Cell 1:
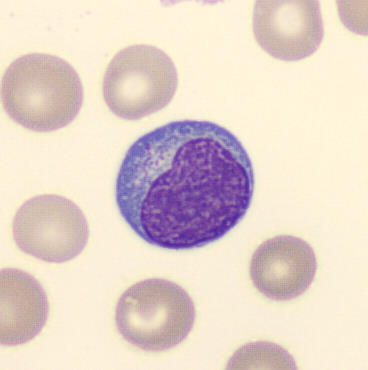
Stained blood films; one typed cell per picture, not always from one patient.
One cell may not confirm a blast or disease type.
Hyperbasophilic/activated lymphocyte.
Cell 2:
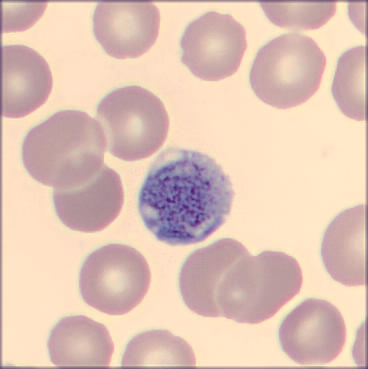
Giant platelet.
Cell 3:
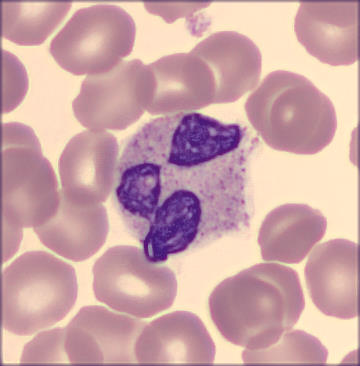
Neutrophil.
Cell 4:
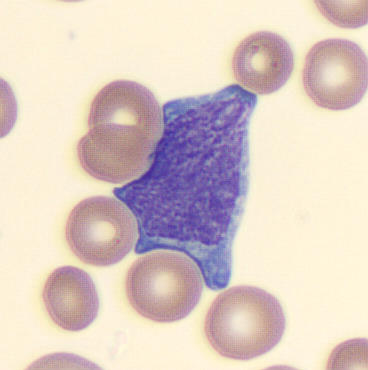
Lymphoblast.